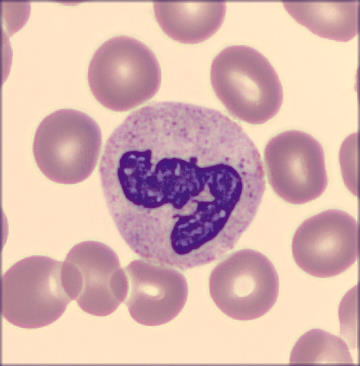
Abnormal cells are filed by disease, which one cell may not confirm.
Stained blood film.
This is a neutrophil.